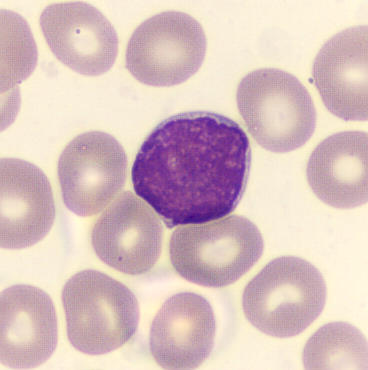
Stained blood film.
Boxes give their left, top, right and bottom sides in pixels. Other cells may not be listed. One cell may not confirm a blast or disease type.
left=130, top=107, right=253, bottom=227: mantle cell lymphoma cell